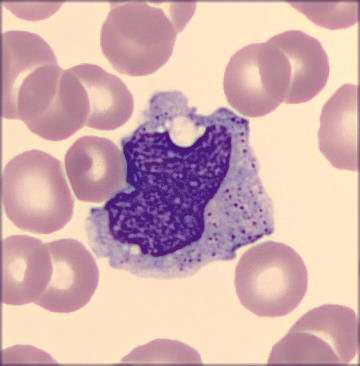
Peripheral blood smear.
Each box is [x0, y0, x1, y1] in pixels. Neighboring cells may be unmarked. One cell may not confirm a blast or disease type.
Monocyte: [86, 89, 271, 284]